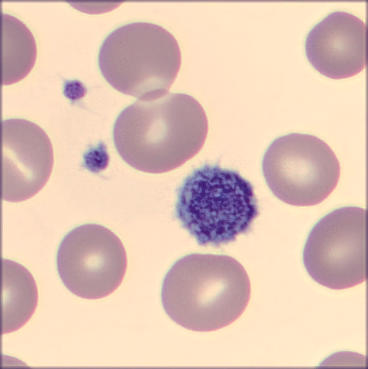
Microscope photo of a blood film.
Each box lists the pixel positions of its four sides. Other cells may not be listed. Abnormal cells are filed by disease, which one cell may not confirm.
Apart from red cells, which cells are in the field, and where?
Giant platelet: left=171, top=163, right=257, bottom=247